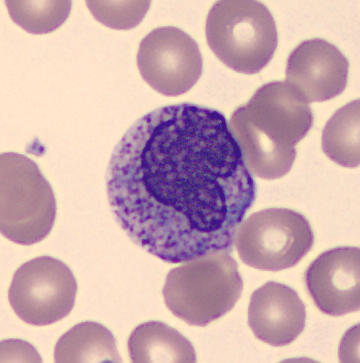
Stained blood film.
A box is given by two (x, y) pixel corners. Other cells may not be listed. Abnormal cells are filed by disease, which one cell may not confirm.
(102, 100)-(255, 265): metamyelocyte